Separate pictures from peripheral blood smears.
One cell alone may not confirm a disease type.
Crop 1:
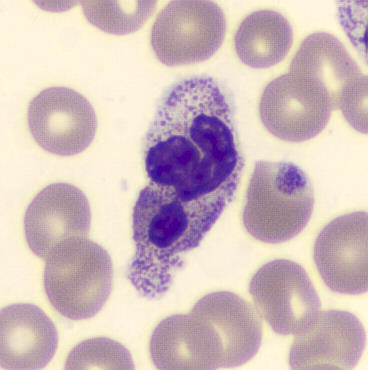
Neutrophil.
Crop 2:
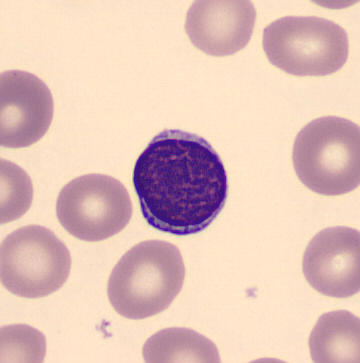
Chronic lymphocytic leukemia cell.
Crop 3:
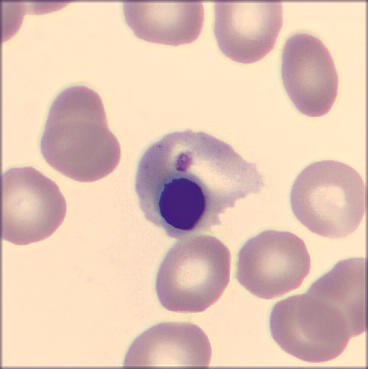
Erythroblast.